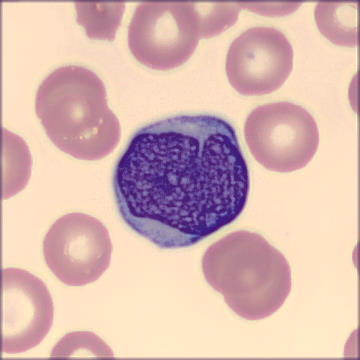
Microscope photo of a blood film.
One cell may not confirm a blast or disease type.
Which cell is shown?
Undifferentiated blast.